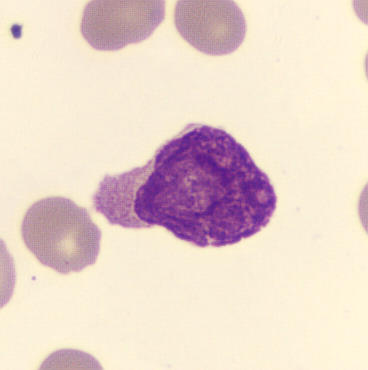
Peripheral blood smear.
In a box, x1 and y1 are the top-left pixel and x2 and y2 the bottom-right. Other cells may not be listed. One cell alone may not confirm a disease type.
Acute promyelocytic leukemia (AML-M3) cell: x1=96 y1=121 x2=279 y2=251